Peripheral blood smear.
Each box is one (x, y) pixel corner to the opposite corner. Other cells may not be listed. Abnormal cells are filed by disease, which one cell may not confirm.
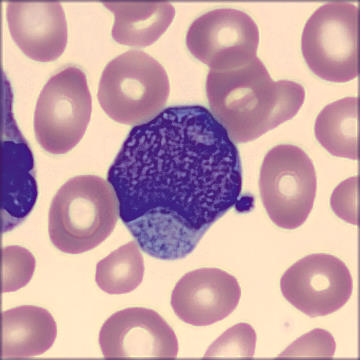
(104, 103) to (244, 261): undifferentiated blast